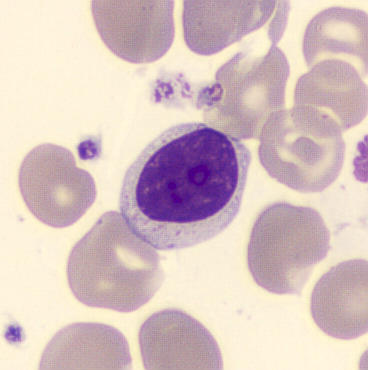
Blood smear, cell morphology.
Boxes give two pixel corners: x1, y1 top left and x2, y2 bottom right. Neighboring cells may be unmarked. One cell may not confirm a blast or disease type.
Large granular lymphocyte: x1=117 y1=121 x2=253 y2=252